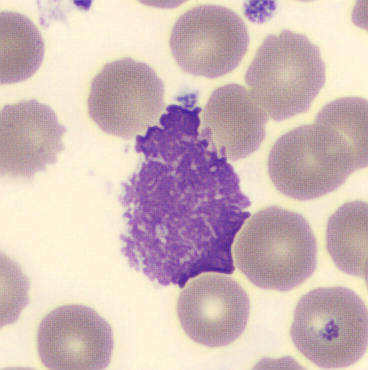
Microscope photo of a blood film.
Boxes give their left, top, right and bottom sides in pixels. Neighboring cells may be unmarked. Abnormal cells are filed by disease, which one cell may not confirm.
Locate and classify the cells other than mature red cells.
Lysed cell: left=116, top=89, right=252, bottom=291